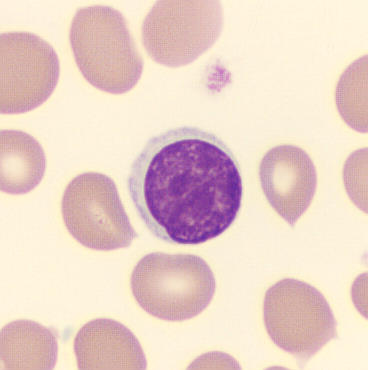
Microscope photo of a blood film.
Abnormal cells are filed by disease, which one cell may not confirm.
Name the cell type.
Sézary cell.